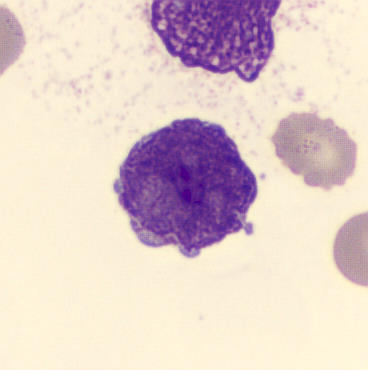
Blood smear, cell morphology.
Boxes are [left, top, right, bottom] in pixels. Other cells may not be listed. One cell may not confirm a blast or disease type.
[112, 116, 259, 259]: acute promyelocytic leukemia (AML-M3) cell
[148, 1, 293, 86]: lysed cell